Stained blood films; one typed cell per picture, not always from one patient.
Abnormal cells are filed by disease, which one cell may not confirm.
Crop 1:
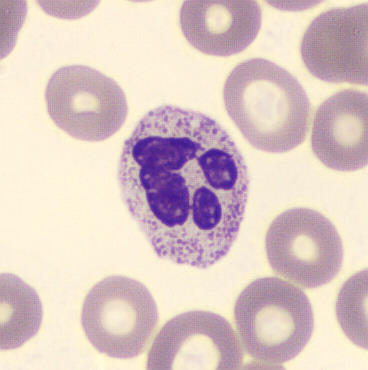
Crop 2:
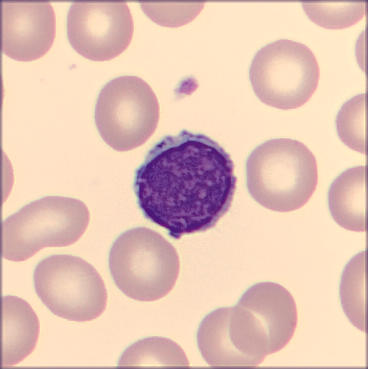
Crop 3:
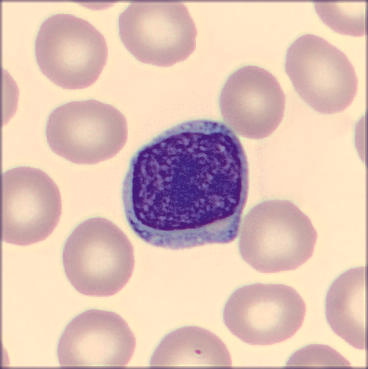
Crop 1: neutrophil
Crop 2: marginal zone lymphoma cell
Crop 3: chronic lymphocytic leukemia cell